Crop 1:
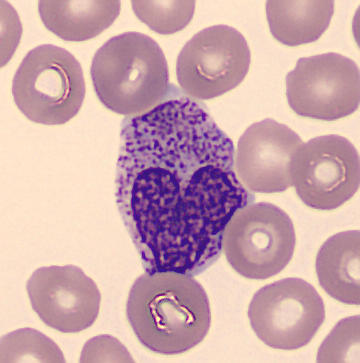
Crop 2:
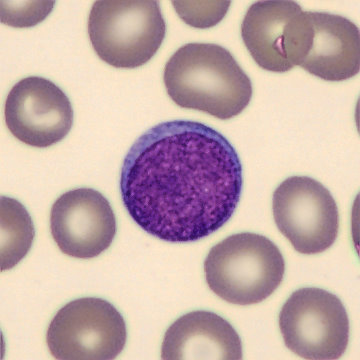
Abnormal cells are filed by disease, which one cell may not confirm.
Stained blood films; one typed cell per picture, not always from one patient.
Crop 1: metamyelocyte
Crop 2: undifferentiated blast